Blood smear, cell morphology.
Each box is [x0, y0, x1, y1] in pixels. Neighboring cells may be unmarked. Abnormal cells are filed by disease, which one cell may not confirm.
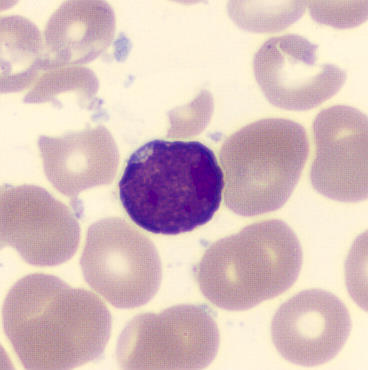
Follicular lymphoma cell: [118, 136, 223, 237]